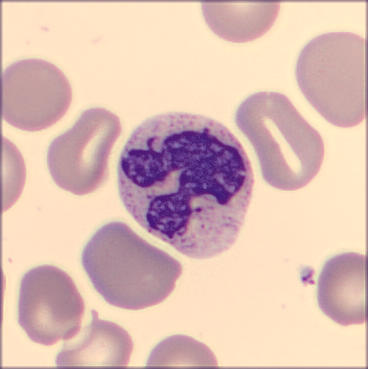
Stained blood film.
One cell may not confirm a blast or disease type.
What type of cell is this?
This is a neutrophil.